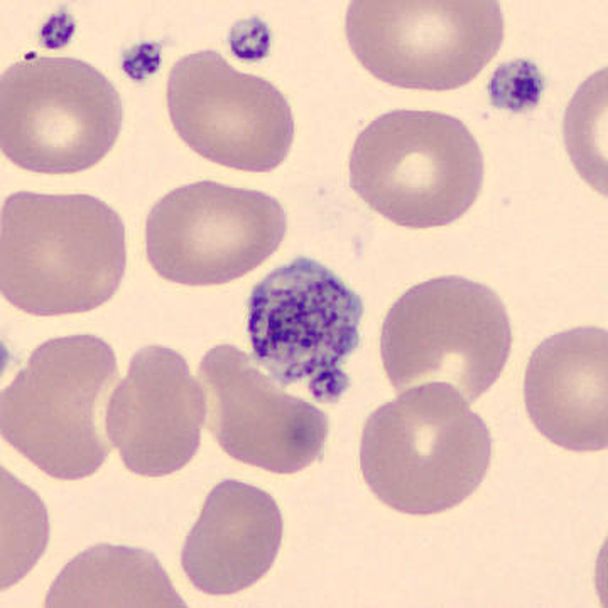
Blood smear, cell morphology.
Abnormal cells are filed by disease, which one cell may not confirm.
Giant platelet.